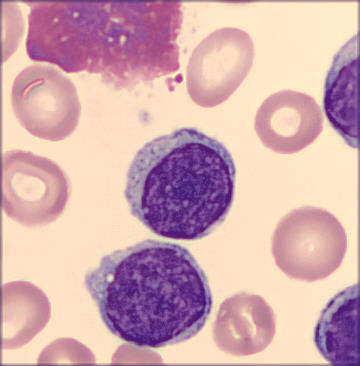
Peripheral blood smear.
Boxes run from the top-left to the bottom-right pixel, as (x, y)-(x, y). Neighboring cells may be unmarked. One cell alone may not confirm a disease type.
Chronic lymphocytic leukemia cell: (85, 238)-(214, 349)
Chronic lymphocytic leukemia cell: (124, 125)-(237, 241)